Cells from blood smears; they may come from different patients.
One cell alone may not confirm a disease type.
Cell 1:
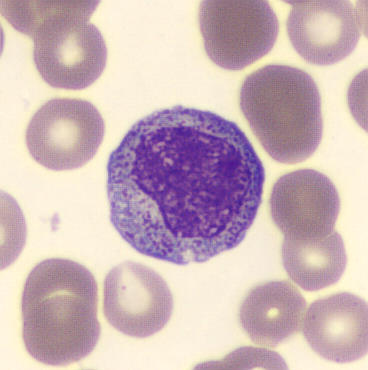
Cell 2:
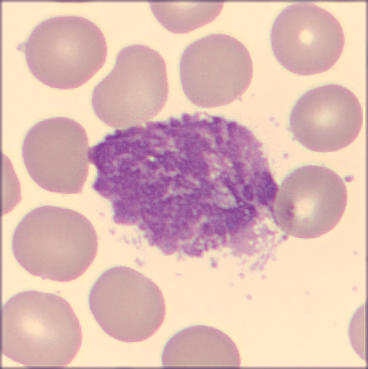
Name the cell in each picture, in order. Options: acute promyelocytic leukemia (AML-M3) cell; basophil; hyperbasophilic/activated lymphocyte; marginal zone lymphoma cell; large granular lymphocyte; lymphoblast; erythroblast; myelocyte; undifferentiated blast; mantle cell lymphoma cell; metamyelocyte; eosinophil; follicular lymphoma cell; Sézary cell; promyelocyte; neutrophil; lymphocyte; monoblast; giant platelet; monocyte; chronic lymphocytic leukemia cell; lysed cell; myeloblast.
Cell 1: promyelocyte
Cell 2: lysed cell